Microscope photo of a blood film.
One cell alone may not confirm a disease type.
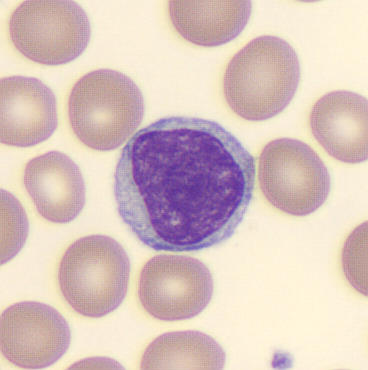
This is a mantle cell lymphoma cell.